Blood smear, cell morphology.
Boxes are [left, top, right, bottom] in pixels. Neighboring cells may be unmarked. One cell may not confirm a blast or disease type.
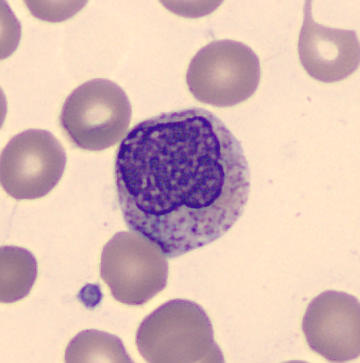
Myelocyte: [112, 106, 252, 259]